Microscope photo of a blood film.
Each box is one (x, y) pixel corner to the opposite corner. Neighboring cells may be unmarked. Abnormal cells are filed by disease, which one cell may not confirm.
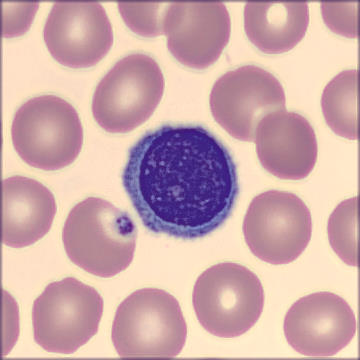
(121, 121) to (241, 241): chronic lymphocytic leukemia cell